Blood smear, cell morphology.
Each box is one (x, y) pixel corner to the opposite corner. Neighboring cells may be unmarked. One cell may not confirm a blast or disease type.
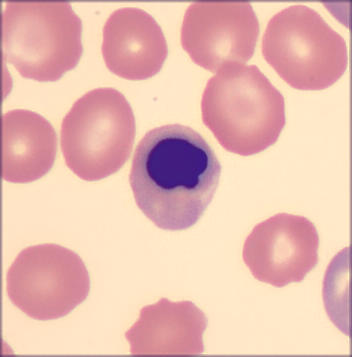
Erythroblast: (129, 122) to (222, 231)